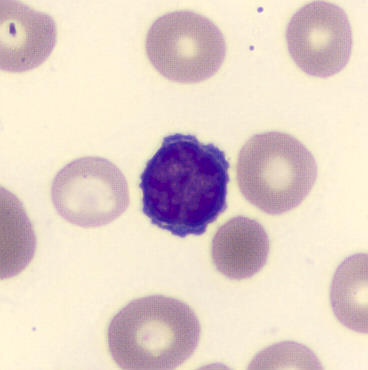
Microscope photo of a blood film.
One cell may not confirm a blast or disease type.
Cell type: lymphocyte.